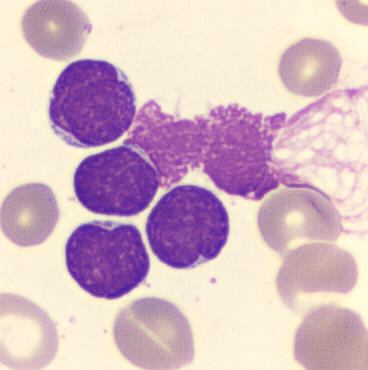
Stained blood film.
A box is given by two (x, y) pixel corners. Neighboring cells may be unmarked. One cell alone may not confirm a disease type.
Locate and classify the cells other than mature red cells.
Follicular lymphoma cell: (47, 58)-(136, 149)
Follicular lymphoma cell: (62, 217)-(149, 299)
Follicular lymphoma cell: (67, 161)-(152, 207)
Follicular lymphoma cell: (151, 182)-(245, 262)
Lysed cell: (161, 82)-(338, 164)
5 cells are marked: follicular lymphoma cell (4) and lysed cell (1).